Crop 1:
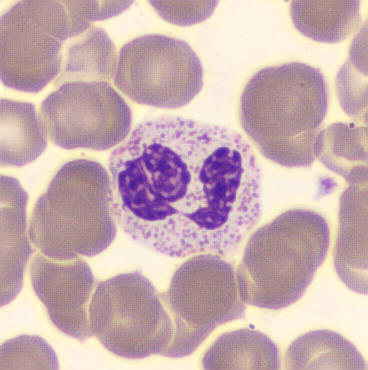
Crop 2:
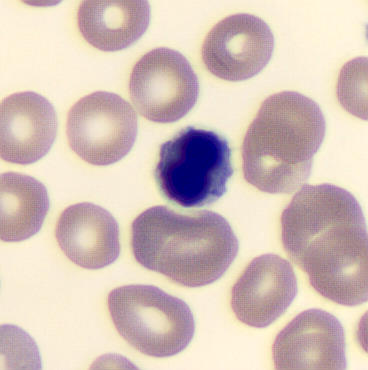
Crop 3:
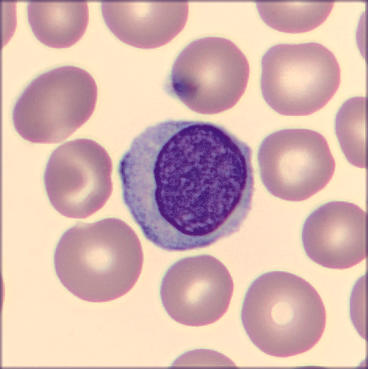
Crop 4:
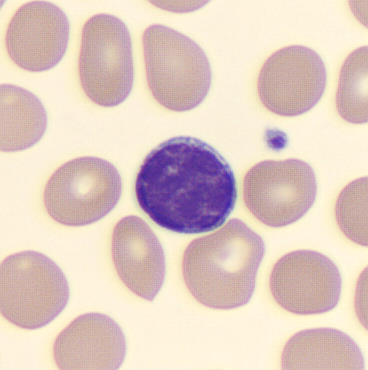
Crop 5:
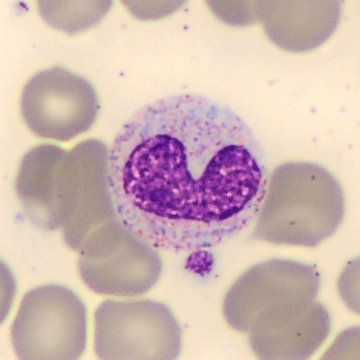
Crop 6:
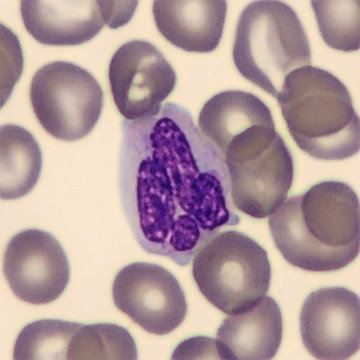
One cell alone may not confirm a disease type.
Separate pictures from peripheral blood smears.
Crop 1: neutrophil
Crop 2: erythroblast
Crop 3: lymphocyte
Crop 4: chronic lymphocytic leukemia cell
Crop 5: neutrophil
Crop 6: neutrophil